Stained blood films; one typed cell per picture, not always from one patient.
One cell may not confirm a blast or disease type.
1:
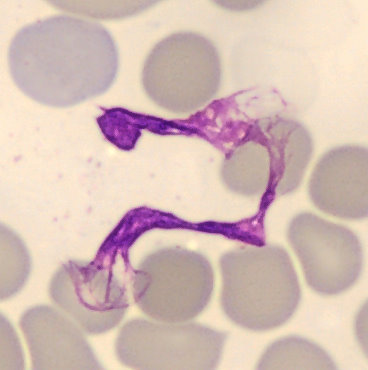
Lysed cell.
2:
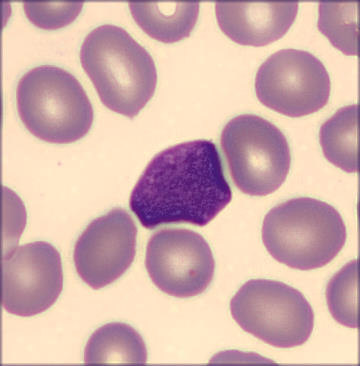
Follicular lymphoma cell.
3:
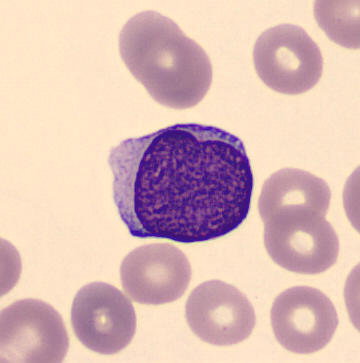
Lymphoblast.
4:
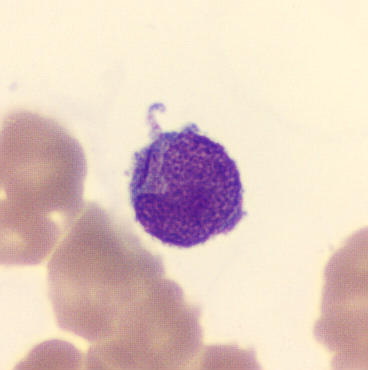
Acute promyelocytic leukemia (AML-M3) cell.
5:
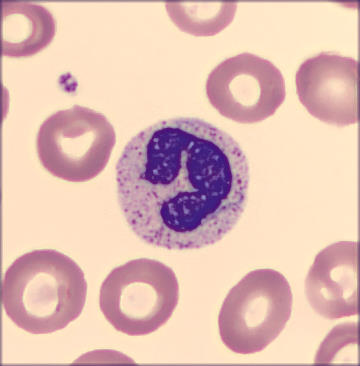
Neutrophil.
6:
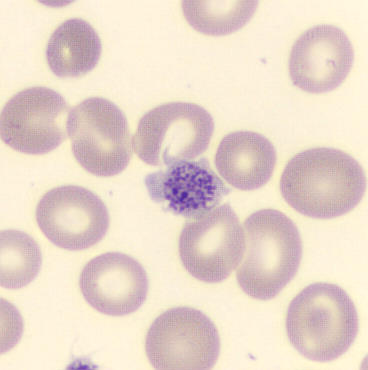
Giant platelet.